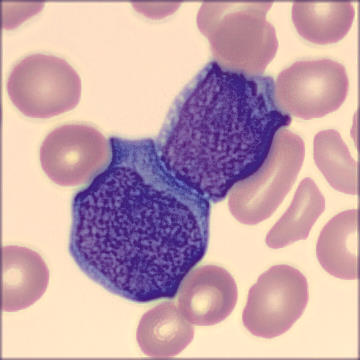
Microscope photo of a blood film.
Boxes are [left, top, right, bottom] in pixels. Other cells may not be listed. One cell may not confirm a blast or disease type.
[65, 137, 212, 303]: lymphoblast
[156, 61, 292, 204]: lymphoblast